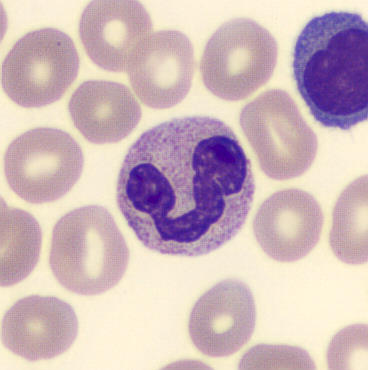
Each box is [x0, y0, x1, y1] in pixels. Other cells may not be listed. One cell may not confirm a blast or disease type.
Blood smear, cell morphology.
[115, 114, 259, 261]: neutrophil